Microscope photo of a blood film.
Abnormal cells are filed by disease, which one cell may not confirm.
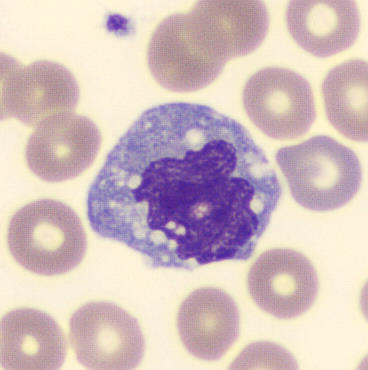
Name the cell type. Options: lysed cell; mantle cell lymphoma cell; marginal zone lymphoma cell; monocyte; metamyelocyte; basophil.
This is a monocyte.